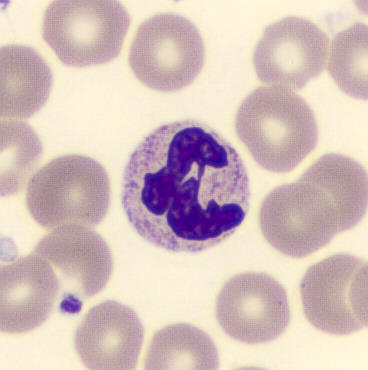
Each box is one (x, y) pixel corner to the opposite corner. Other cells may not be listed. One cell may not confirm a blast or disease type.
Microscope photo of a blood film.
Neutrophil: (120, 117) to (253, 255)